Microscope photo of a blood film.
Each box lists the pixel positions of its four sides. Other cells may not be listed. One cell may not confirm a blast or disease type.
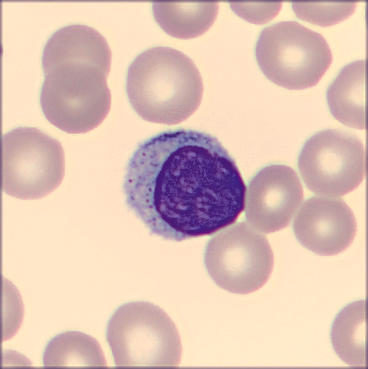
left=123, top=126, right=246, bottom=241: large granular lymphocyte